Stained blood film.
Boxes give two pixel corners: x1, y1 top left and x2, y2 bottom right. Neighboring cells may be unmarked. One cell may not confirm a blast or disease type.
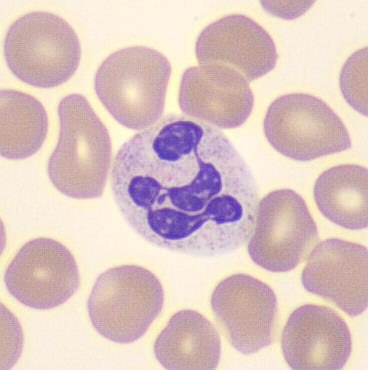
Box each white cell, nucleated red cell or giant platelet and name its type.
Neutrophil: x1=109 y1=115 x2=261 y2=261